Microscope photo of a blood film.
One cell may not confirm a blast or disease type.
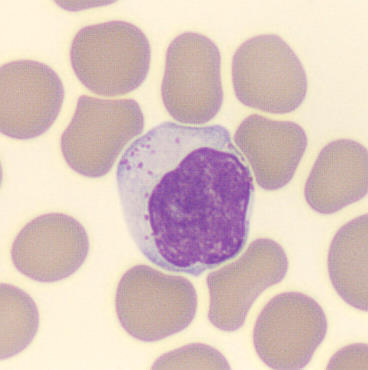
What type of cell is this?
This is a large granular lymphocyte.